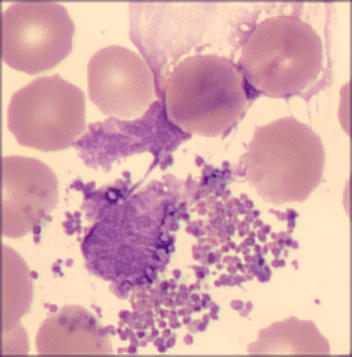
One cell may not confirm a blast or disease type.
Microscope photo of a blood film.
This is an eosinophil.